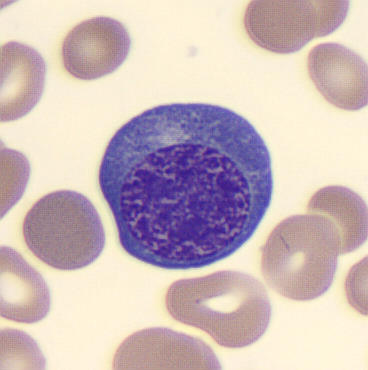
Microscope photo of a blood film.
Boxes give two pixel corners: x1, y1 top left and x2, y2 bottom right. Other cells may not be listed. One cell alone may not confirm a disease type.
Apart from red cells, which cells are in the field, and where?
Erythroblast: x1=96 y1=98 x2=277 y2=273